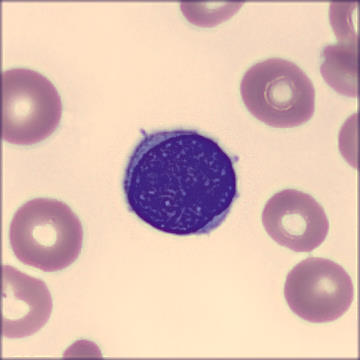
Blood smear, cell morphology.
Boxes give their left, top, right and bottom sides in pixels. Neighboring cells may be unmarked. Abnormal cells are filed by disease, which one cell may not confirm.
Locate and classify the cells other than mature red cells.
Undifferentiated blast: left=122, top=125, right=239, bottom=237